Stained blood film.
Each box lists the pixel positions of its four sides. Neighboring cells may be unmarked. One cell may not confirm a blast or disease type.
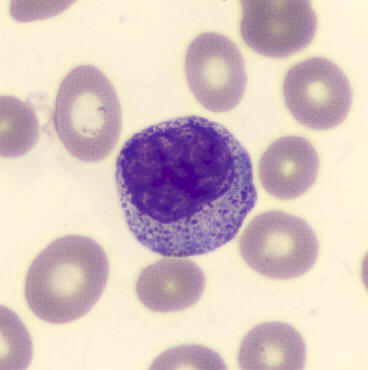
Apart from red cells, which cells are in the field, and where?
Myelocyte: left=112, top=112, right=260, bottom=261